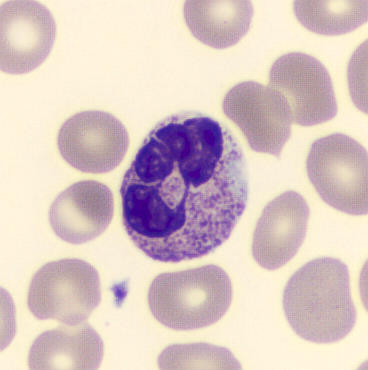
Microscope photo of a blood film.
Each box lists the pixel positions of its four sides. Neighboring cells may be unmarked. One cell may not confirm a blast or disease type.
left=118, top=108, right=252, bottom=265: neutrophil